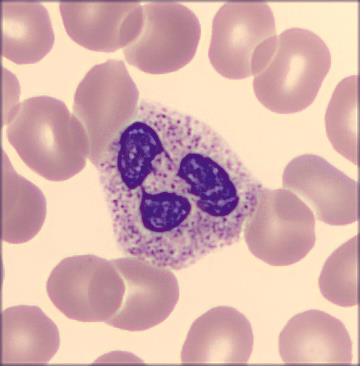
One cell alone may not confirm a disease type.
Stained blood film.
Neutrophil.